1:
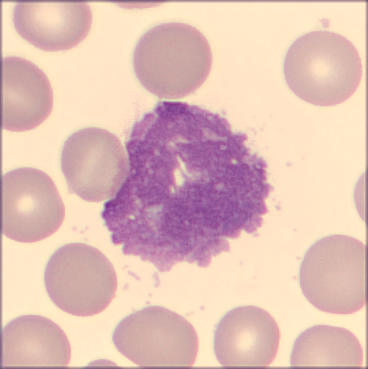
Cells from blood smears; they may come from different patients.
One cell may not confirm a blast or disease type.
Lysed cell.
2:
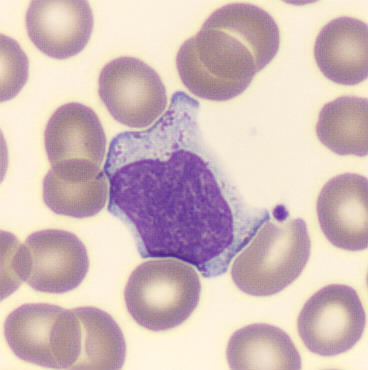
Large granular lymphocyte.
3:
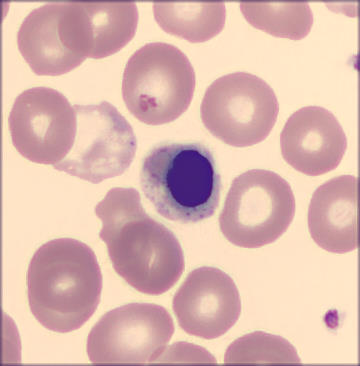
Erythroblast.
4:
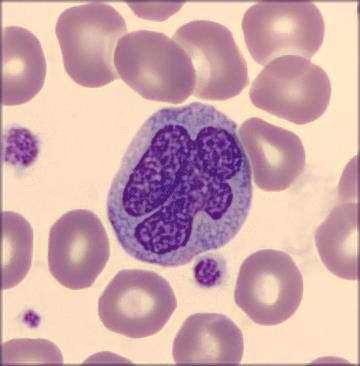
Monocyte.
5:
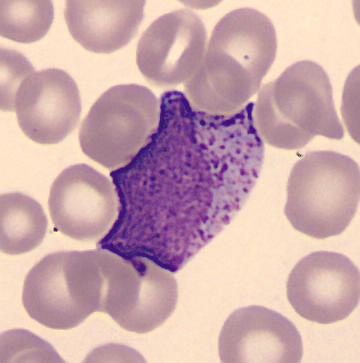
Basophil.
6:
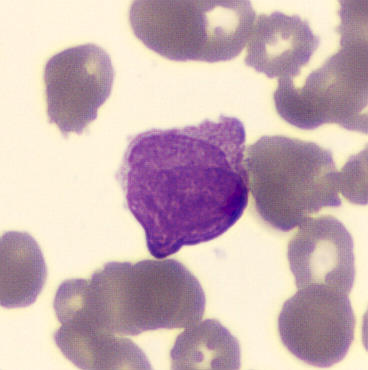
Acute promyelocytic leukemia (AML-M3) cell.
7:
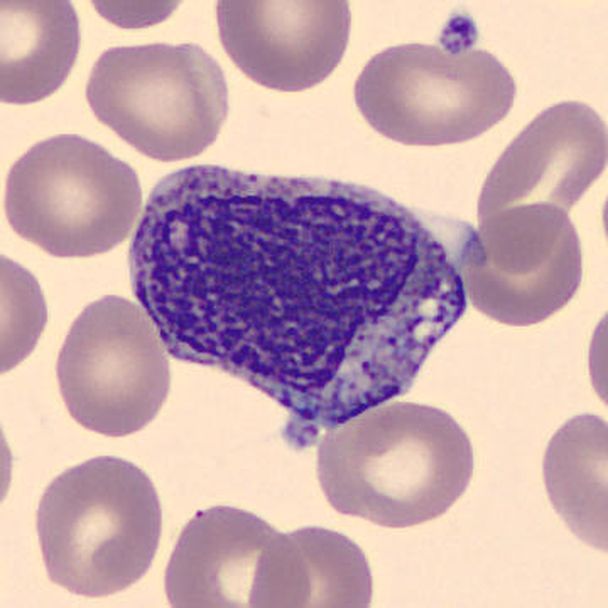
Promyelocyte.
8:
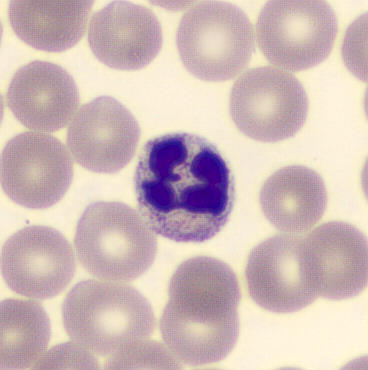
Neutrophil.